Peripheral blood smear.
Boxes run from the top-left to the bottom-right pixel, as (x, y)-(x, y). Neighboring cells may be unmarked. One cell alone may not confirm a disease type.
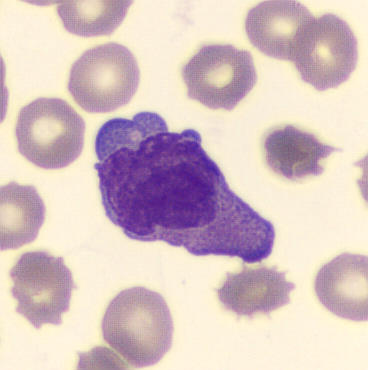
Acute promyelocytic leukemia (AML-M3) cell: (90, 105)-(268, 258)